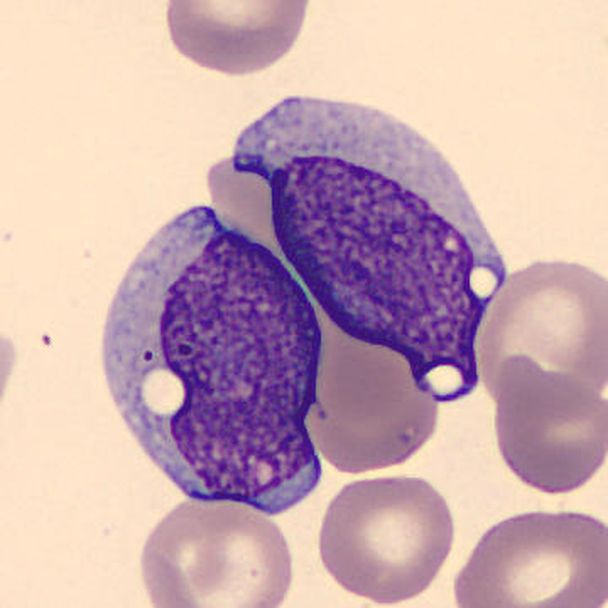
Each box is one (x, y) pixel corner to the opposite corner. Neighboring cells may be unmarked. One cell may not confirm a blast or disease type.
Stained blood film.
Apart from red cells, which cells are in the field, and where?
Myeloblast: (99, 205) to (327, 515)
Myeloblast: (261, 95) to (564, 473)